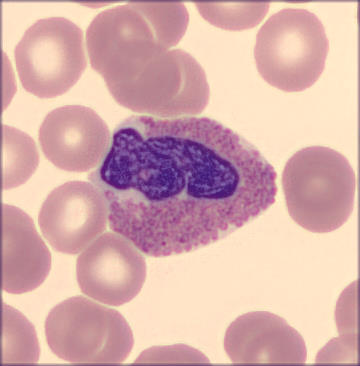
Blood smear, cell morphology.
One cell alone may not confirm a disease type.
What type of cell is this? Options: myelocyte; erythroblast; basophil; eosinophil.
This is an eosinophil.